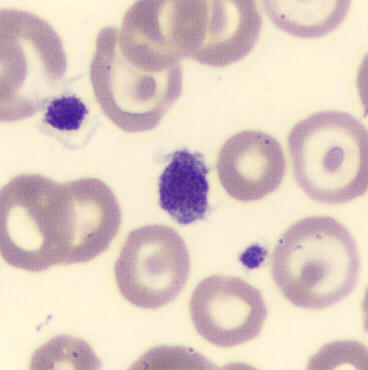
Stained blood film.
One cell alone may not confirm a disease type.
Giant platelet.